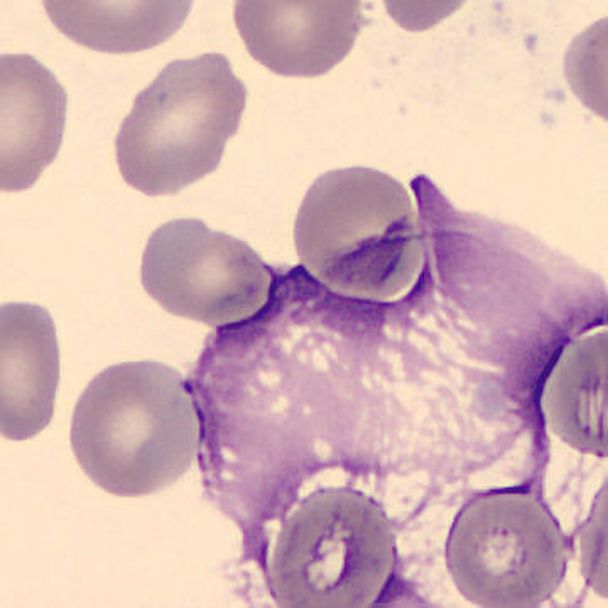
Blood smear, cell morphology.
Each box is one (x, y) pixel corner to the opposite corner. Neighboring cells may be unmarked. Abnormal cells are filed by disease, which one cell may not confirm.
Lysed cell: (193, 180) to (607, 604)